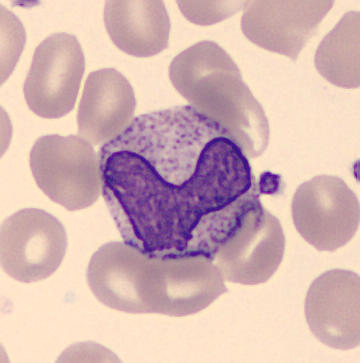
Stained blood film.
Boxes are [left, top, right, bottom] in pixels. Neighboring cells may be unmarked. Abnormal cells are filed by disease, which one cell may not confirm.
Metamyelocyte: [96, 103, 260, 272]